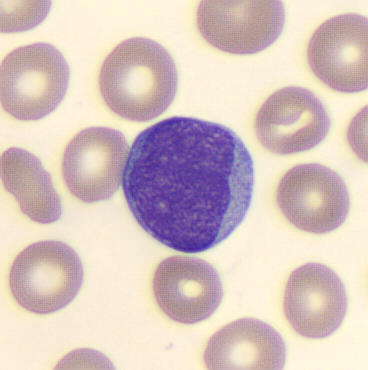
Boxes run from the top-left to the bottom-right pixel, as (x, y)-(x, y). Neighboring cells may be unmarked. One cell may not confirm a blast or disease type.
Peripheral blood smear.
Myeloblast: (118, 112)-(260, 255)